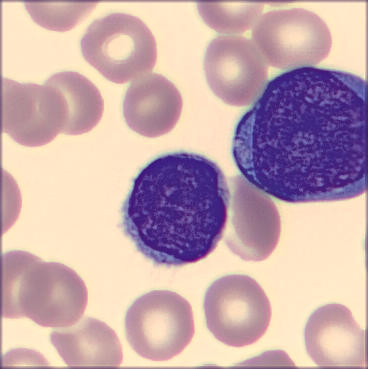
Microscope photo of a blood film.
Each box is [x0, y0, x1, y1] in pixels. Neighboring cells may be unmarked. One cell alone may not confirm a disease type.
[118, 148, 230, 268]: lymphoblast
[231, 67, 367, 204]: lymphoblast